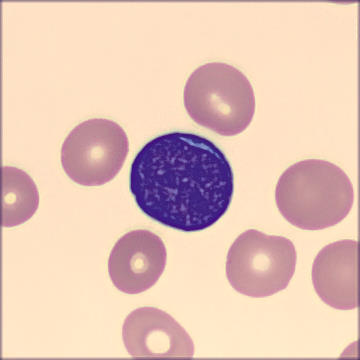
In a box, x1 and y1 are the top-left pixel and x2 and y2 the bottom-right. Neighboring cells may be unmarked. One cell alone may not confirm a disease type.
Stained blood film.
Lymphoblast: x1=127 y1=129 x2=236 y2=233